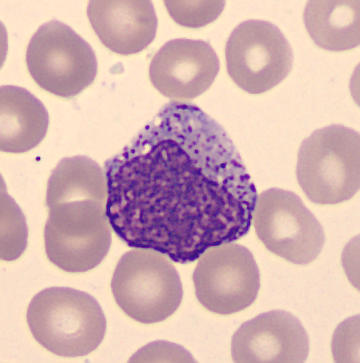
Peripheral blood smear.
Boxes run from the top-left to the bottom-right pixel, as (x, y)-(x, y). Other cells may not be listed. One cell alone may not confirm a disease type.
(102, 101)-(258, 265): myelocyte